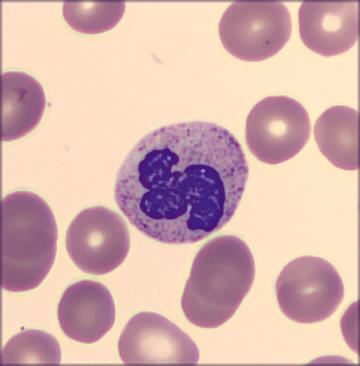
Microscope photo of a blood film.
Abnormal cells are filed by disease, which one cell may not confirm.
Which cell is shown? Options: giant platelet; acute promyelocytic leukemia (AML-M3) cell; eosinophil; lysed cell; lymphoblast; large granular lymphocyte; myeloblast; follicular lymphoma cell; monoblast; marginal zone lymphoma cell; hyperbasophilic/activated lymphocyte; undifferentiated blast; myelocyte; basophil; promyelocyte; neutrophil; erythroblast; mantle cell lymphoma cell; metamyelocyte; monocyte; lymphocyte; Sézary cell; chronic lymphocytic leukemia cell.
Neutrophil.